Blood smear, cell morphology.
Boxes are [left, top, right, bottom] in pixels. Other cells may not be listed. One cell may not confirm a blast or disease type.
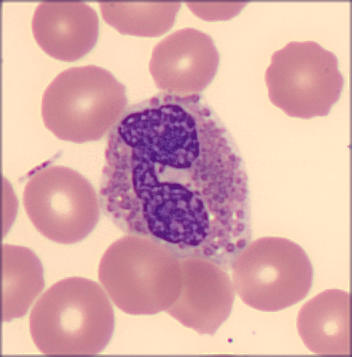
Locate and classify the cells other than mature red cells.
Eosinophil: [97, 89, 251, 268]